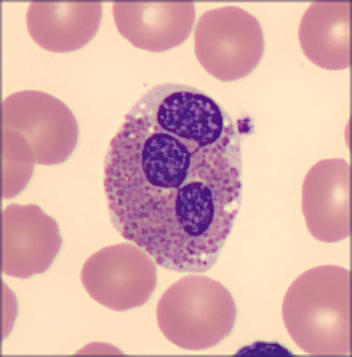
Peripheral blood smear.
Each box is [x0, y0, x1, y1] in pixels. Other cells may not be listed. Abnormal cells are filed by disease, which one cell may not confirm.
[101, 80, 244, 275]: eosinophil
[206, 338, 323, 357]: eosinophil